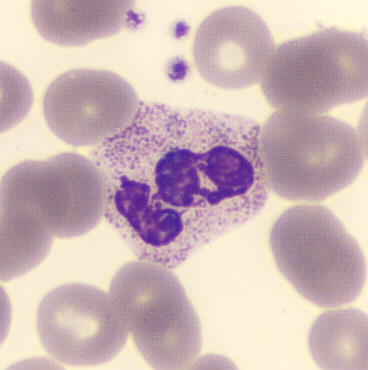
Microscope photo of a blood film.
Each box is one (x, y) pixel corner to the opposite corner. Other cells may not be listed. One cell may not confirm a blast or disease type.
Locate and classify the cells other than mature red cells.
Neutrophil: (97, 100) to (268, 271)